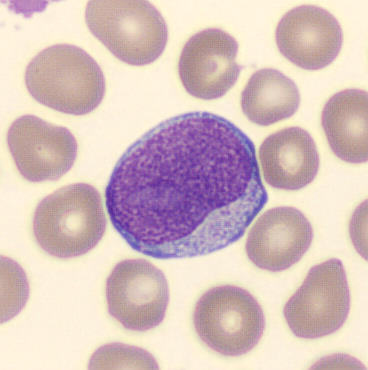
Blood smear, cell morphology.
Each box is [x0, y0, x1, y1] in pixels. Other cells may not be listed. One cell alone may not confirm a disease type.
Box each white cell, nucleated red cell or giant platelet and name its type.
Monoblast: [0, 0, 82, 16]
Monoblast: [104, 107, 269, 259]